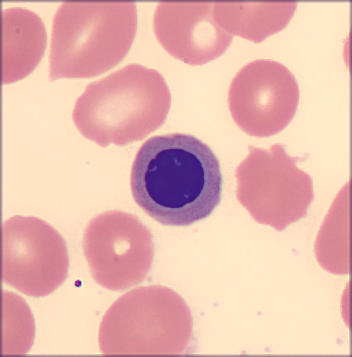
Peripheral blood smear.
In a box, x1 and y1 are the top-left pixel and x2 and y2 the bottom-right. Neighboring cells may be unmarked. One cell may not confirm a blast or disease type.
Erythroblast: x1=130 y1=130 x2=223 y2=227